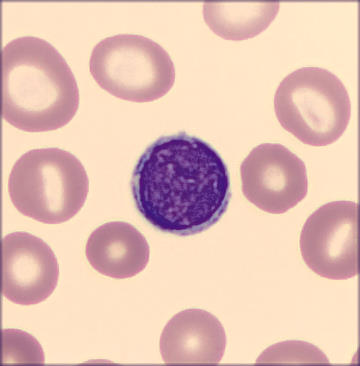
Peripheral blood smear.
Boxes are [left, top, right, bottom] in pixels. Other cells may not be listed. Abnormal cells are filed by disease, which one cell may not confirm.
Chronic lymphocytic leukemia cell: [130, 132, 231, 237]